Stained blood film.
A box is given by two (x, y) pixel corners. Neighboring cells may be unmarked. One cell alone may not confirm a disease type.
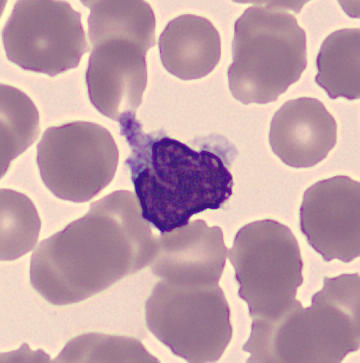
Lymphocyte: (123, 129)-(238, 232)